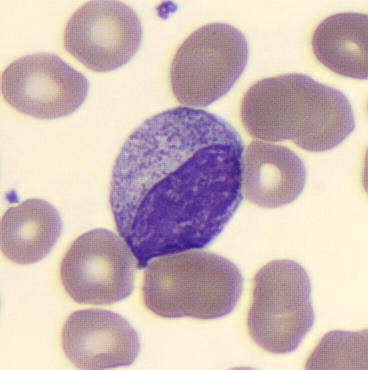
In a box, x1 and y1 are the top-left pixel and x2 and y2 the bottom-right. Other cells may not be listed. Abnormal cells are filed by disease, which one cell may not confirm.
Peripheral blood smear.
x1=105 y1=104 x2=248 y2=270: myelocyte